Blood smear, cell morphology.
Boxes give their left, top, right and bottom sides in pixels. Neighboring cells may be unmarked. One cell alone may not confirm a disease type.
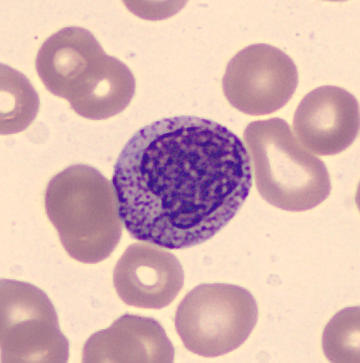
left=109, top=113, right=254, bottom=251: myelocyte